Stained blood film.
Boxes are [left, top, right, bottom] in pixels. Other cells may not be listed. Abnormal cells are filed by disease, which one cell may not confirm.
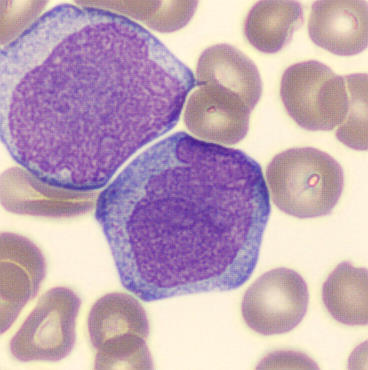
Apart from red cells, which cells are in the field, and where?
Monoblast: [8, 2, 161, 205]
Monoblast: [93, 129, 274, 302]